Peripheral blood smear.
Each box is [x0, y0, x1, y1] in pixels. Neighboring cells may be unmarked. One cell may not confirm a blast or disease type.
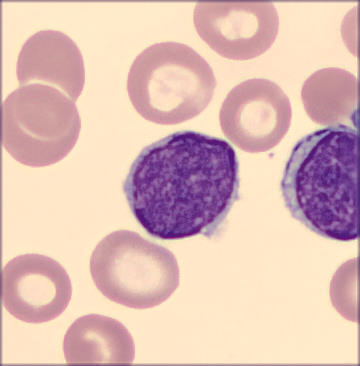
Chronic lymphocytic leukemia cell: [122, 130, 240, 240]
Chronic lymphocytic leukemia cell: [278, 122, 359, 242]